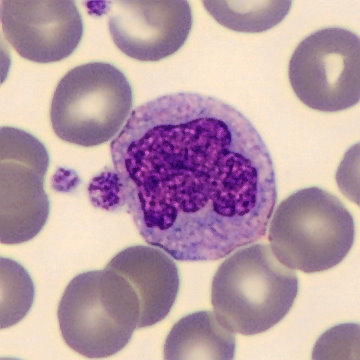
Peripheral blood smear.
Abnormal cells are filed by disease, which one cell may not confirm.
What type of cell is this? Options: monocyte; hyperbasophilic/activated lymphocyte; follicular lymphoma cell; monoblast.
The cell is a monocyte.